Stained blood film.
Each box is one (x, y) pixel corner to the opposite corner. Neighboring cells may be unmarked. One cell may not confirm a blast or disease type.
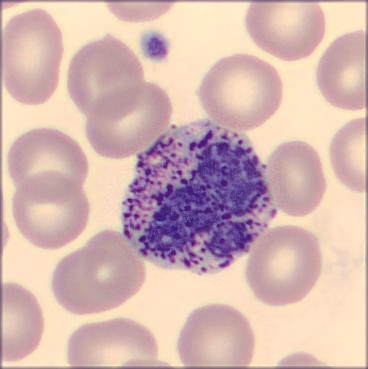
Basophil: (117, 119) to (276, 276)